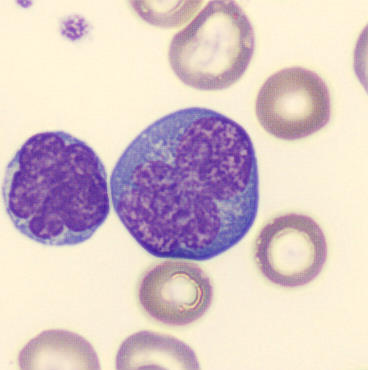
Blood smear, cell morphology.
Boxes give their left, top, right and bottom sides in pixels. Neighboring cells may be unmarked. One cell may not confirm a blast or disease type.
Lymphocyte: left=1, top=109, right=105, bottom=251
Hyperbasophilic/activated lymphocyte: left=108, top=106, right=264, bottom=262